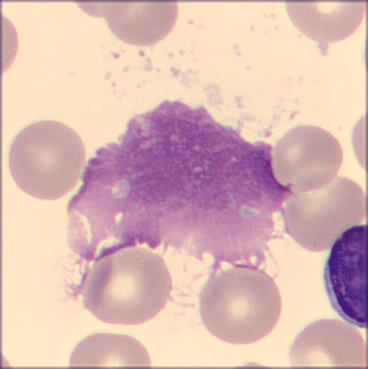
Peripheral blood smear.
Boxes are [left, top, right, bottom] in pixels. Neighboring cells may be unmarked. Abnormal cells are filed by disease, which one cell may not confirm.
[72, 104, 283, 306]: lysed cell